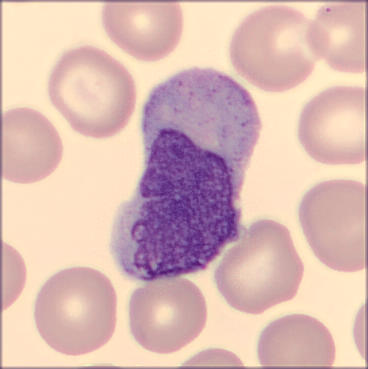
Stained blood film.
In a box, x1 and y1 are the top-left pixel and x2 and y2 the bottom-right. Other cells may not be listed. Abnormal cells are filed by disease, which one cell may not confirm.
x1=112 y1=64 x2=259 y2=283: monocyte